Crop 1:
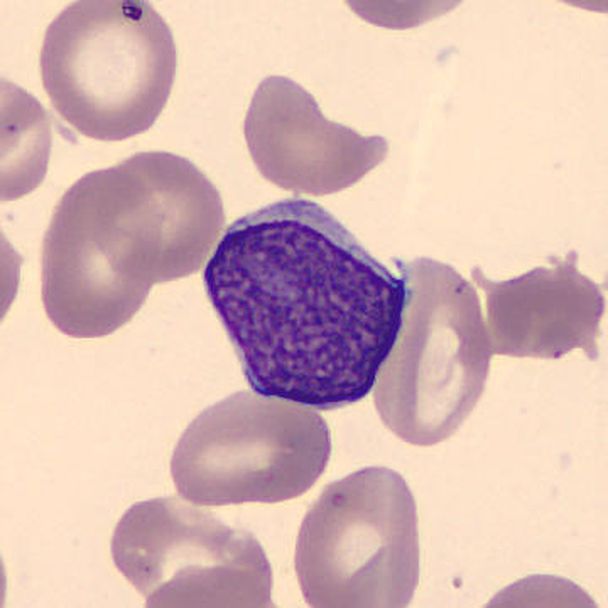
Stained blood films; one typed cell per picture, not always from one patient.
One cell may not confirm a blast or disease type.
Undifferentiated blast.
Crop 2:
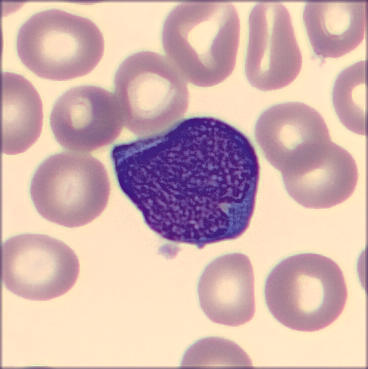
Lymphoblast.